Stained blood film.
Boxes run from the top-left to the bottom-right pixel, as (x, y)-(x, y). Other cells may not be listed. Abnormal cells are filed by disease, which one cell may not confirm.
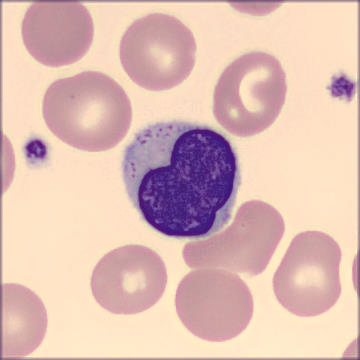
Large granular lymphocyte: (122, 118)-(241, 238)